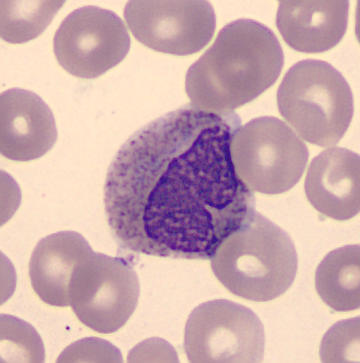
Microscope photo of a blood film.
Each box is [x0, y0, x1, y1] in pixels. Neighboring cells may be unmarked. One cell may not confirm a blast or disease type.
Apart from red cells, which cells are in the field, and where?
Metamyelocyte: [100, 105, 254, 262]